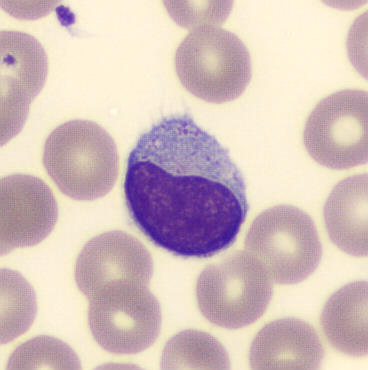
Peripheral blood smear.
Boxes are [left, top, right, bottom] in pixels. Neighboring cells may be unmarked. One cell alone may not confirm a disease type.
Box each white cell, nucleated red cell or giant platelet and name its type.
Large granular lymphocyte: [122, 99, 251, 247]